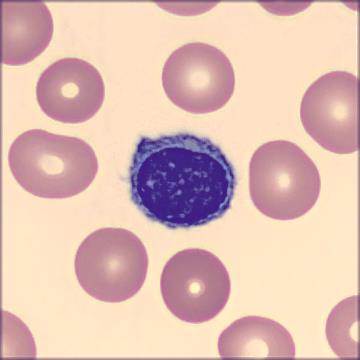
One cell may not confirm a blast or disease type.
Blood smear, cell morphology.
Classified as a chronic lymphocytic leukemia cell.